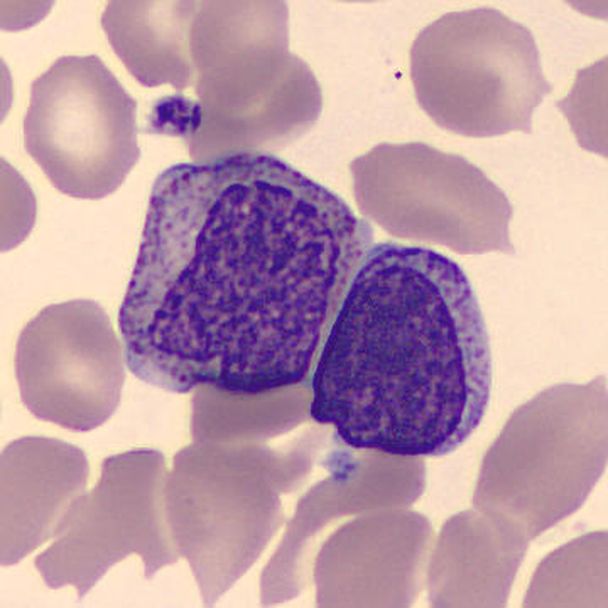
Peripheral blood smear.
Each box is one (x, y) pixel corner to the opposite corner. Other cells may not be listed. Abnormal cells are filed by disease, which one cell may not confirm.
Metamyelocyte: (116, 148) to (361, 406)
Lysed cell: (305, 220) to (461, 440)